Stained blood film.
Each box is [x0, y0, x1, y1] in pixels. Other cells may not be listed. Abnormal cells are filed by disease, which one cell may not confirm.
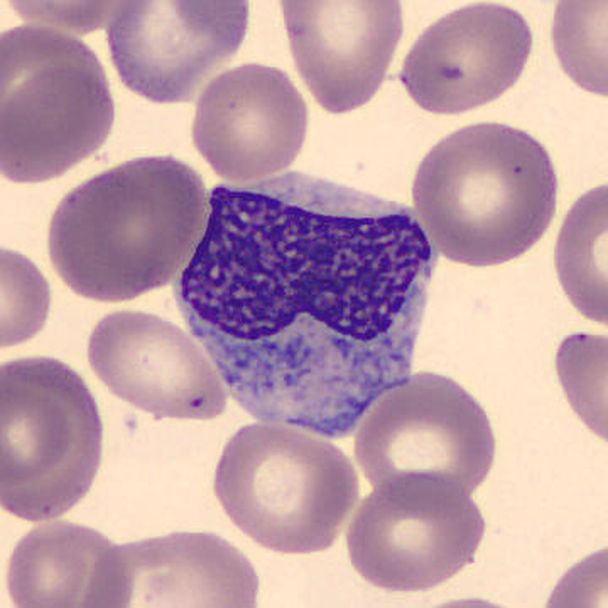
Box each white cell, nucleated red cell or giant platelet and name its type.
Metamyelocyte: [176, 164, 439, 438]